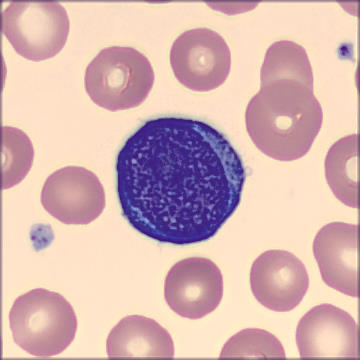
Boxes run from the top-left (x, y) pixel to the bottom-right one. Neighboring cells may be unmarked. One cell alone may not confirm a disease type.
Blood smear, cell morphology.
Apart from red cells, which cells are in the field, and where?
Lymphoblast: (113, 114) to (248, 247)